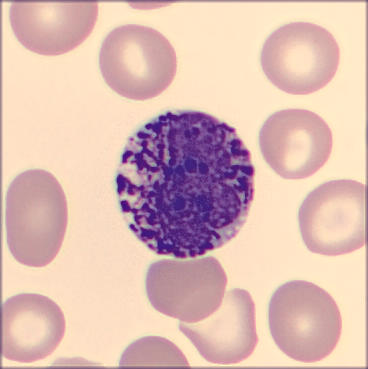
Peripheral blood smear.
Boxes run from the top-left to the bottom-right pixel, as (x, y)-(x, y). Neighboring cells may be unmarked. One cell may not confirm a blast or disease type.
Basophil: (112, 106)-(256, 259)